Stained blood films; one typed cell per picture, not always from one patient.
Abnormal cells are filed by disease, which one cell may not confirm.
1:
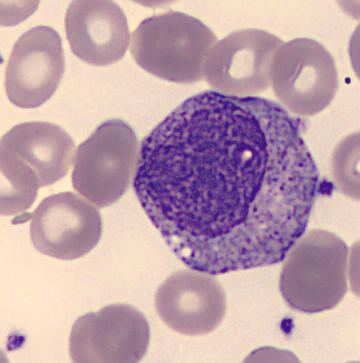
Promyelocyte.
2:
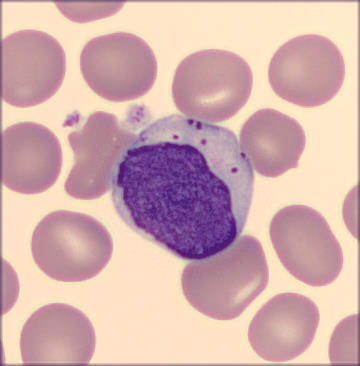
Large granular lymphocyte.
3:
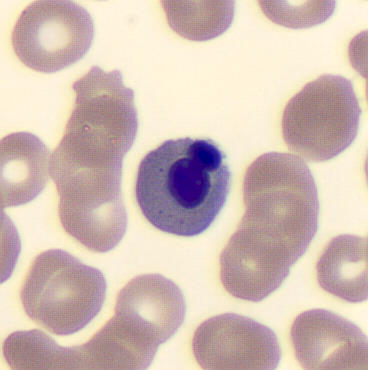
Erythroblast.
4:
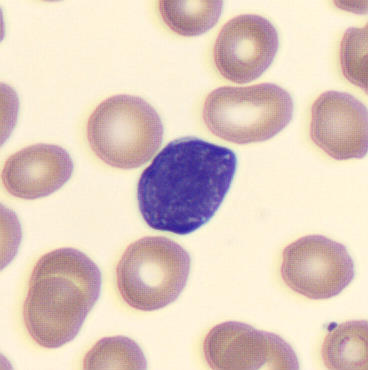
Lymphoblast.
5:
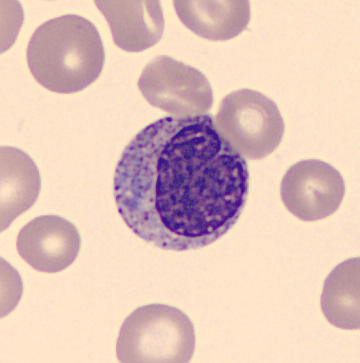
Myelocyte.
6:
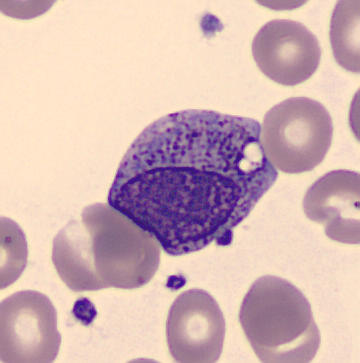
Promyelocyte.
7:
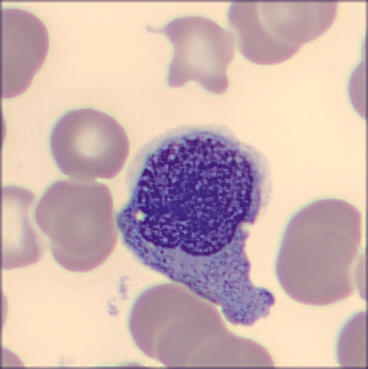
Monocyte.
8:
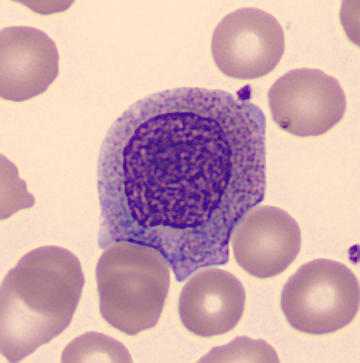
Monocyte.